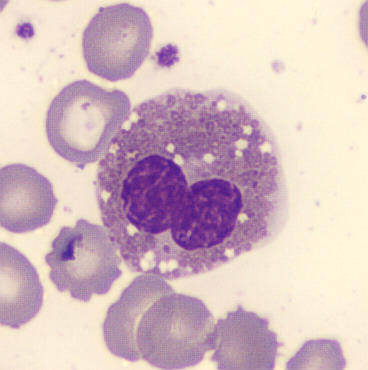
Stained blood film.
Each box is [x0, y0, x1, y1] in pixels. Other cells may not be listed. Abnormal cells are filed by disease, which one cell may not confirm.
Eosinophil: [95, 85, 288, 281]